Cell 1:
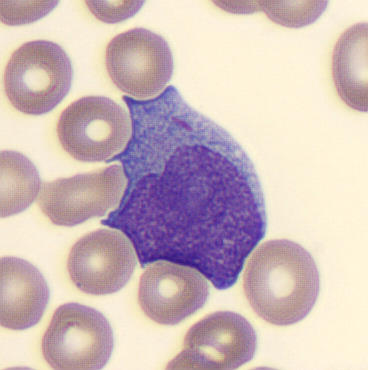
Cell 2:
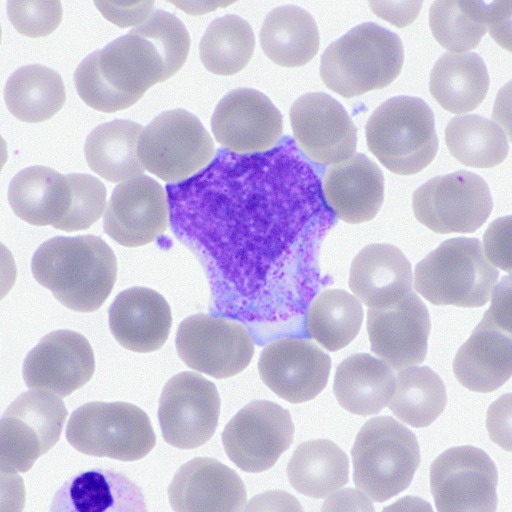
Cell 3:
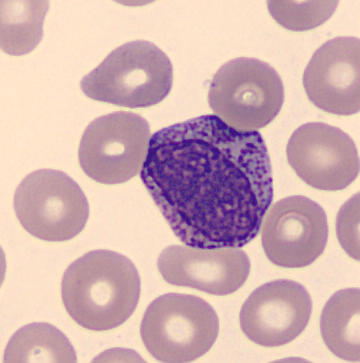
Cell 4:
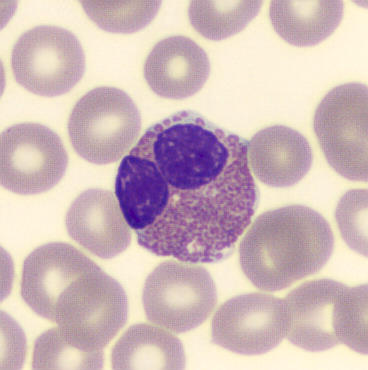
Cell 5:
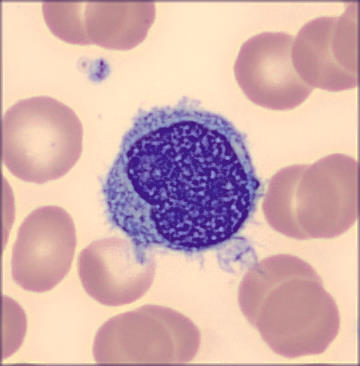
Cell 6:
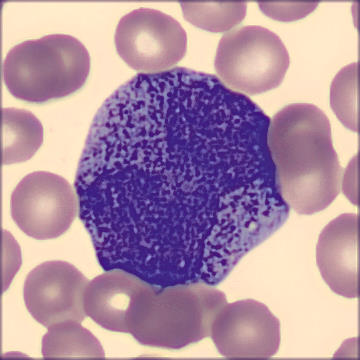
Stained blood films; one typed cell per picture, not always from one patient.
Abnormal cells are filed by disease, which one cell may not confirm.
Cell 1: myeloblast
Cell 2: promyelocyte
Cell 3: myelocyte
Cell 4: eosinophil
Cell 5: marginal zone lymphoma cell
Cell 6: acute promyelocytic leukemia (AML-M3) cell